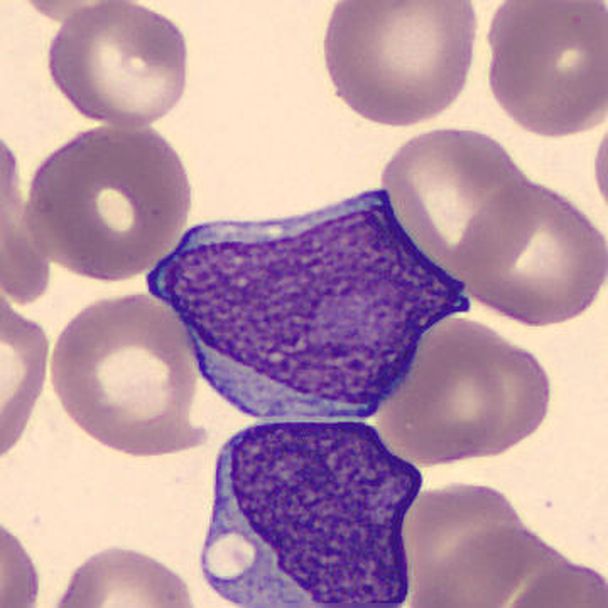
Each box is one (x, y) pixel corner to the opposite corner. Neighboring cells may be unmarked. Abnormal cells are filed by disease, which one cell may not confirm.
Microscope photo of a blood film.
Myeloblast: (145, 190) to (466, 425)
Myeloblast: (201, 414) to (421, 606)